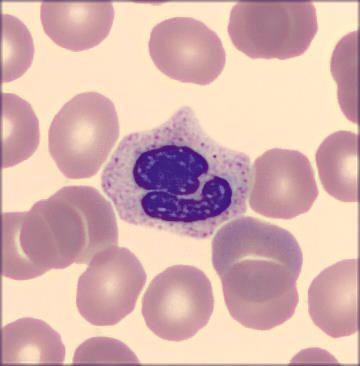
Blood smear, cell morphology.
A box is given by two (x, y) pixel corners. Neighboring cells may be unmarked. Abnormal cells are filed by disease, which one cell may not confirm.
(100, 108)-(250, 241): neutrophil